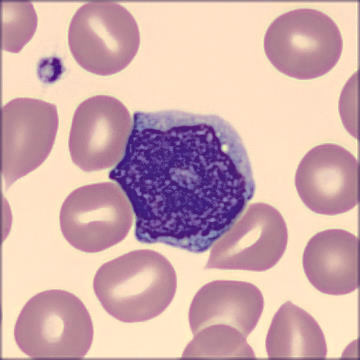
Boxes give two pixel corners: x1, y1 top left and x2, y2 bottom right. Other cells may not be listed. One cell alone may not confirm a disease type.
Peripheral blood smear.
Chronic lymphocytic leukemia cell: x1=111 y1=105 x2=255 y2=253